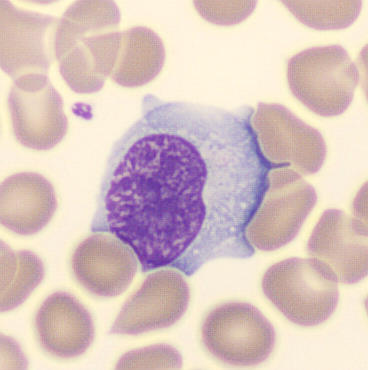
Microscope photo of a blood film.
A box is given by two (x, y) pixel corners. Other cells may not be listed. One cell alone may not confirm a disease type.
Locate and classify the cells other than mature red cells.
Hyperbasophilic/activated lymphocyte: (92, 97)-(270, 280)